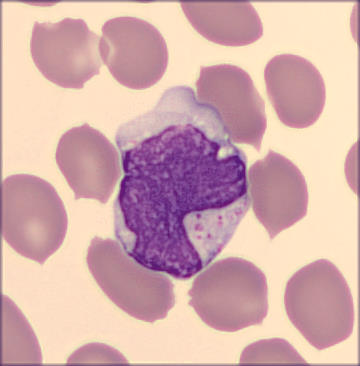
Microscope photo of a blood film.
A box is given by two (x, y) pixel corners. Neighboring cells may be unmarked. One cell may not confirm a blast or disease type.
(113, 87)-(252, 284): large granular lymphocyte